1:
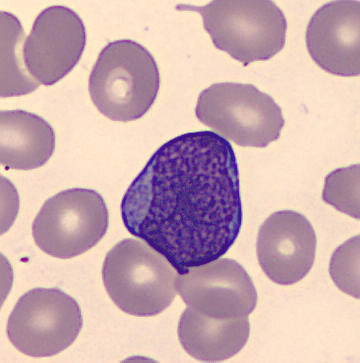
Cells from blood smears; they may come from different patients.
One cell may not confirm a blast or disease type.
Myeloblast.
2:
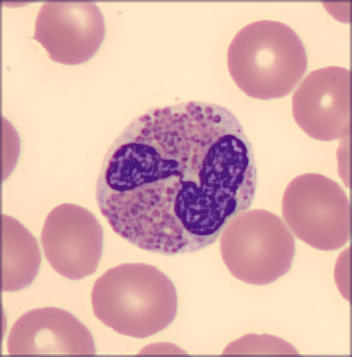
Eosinophil.